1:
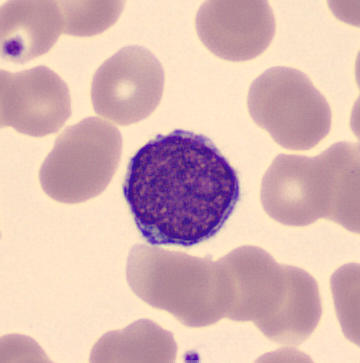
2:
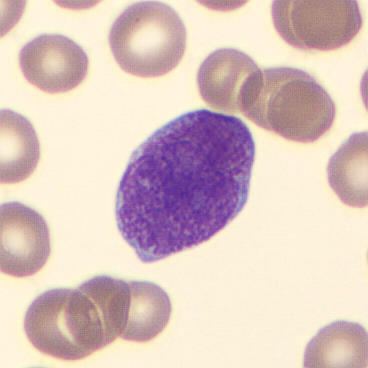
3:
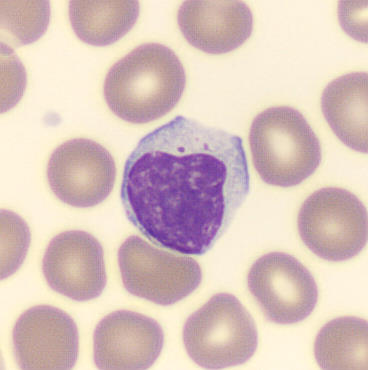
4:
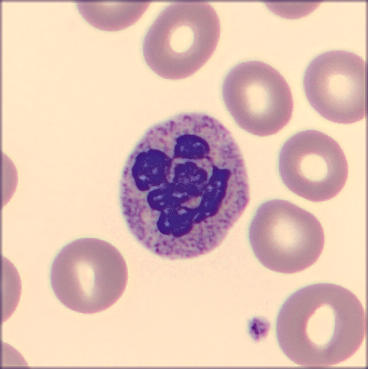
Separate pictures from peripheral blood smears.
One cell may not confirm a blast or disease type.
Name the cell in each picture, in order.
1: marginal zone lymphoma cell
2: acute promyelocytic leukemia (AML-M3) cell
3: large granular lymphocyte
4: neutrophil